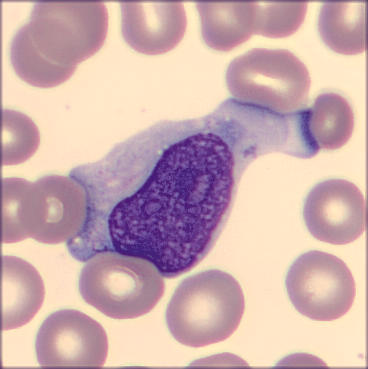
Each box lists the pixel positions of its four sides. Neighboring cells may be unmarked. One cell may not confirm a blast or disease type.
Peripheral blood smear.
Hyperbasophilic/activated lymphocyte: left=68, top=110, right=268, bottom=279